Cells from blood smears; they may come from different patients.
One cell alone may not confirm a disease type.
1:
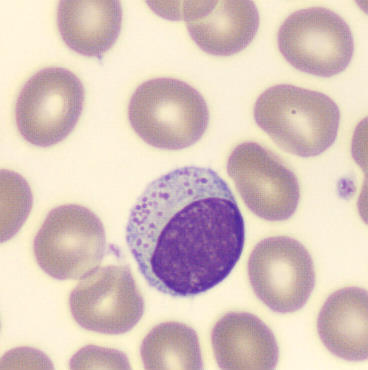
Large granular lymphocyte.
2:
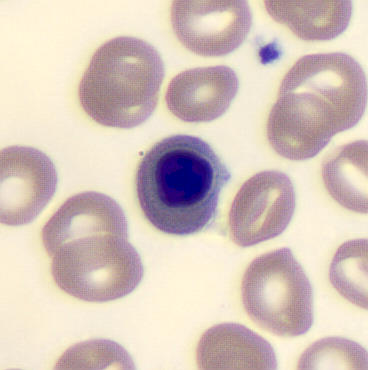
Erythroblast.